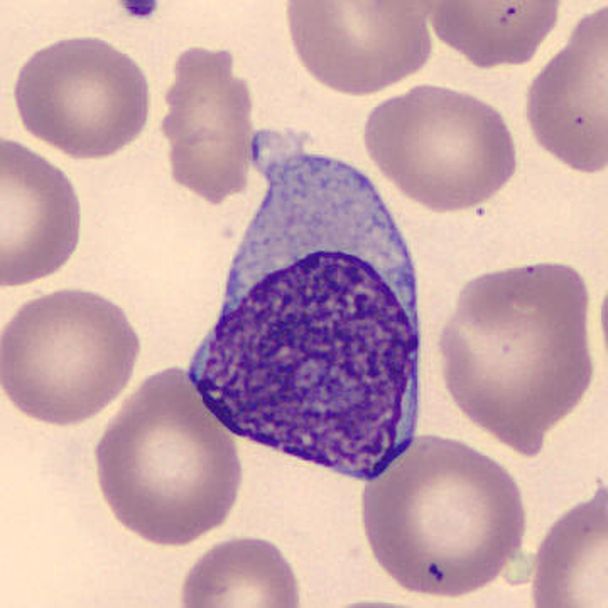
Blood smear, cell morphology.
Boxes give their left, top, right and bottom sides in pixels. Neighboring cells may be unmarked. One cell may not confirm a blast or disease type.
left=185, top=143, right=423, bottom=485: myeloblast